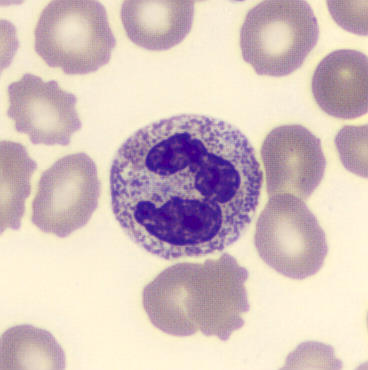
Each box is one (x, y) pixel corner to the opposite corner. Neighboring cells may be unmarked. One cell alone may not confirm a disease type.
Microscope photo of a blood film.
Neutrophil: (107, 107) to (265, 260)